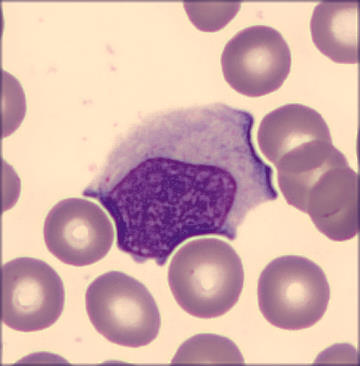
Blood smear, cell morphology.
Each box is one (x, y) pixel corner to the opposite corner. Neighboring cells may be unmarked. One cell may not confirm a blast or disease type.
(92, 103) to (273, 267): hyperbasophilic/activated lymphocyte